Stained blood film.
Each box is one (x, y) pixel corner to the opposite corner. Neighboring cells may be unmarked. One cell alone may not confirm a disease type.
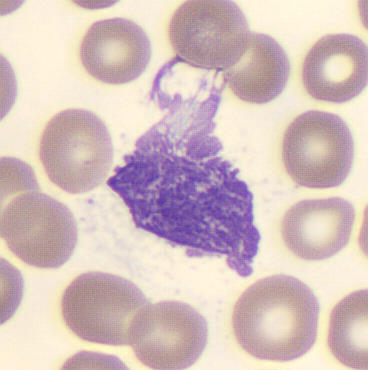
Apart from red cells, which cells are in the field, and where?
Lysed cell: (106, 116) to (262, 273)